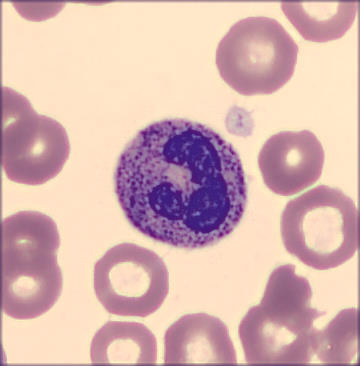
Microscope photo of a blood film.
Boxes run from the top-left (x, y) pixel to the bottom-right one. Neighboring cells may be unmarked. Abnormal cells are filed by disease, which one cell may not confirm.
Neutrophil: (111, 116) to (250, 251)